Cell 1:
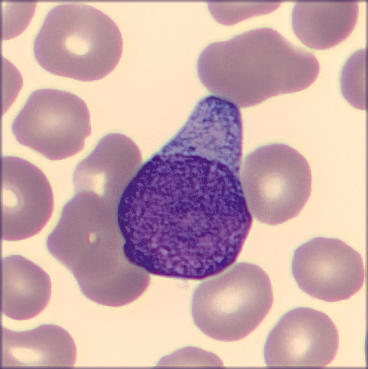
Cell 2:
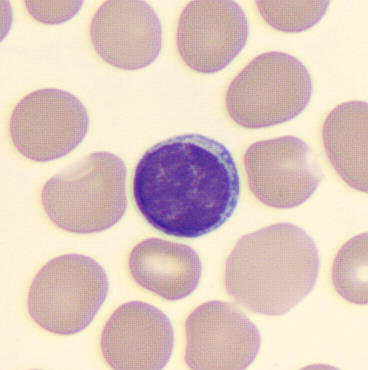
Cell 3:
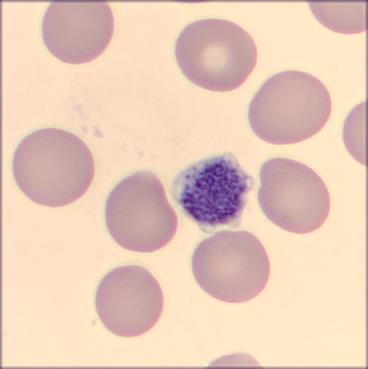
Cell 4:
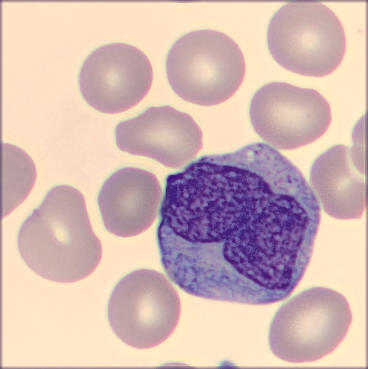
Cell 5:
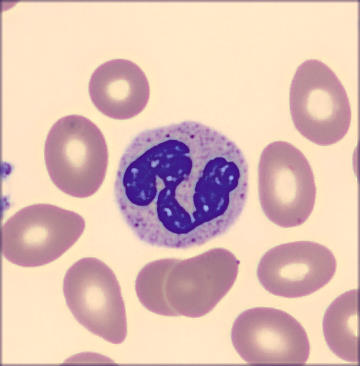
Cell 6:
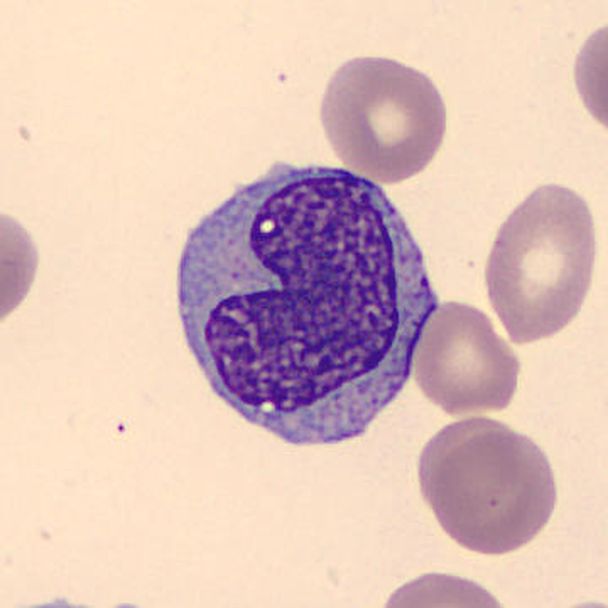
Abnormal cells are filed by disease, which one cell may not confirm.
Separate pictures from peripheral blood smears.
Cell 1: myeloblast
Cell 2: chronic lymphocytic leukemia cell
Cell 3: giant platelet
Cell 4: monocyte
Cell 5: neutrophil
Cell 6: monoblast